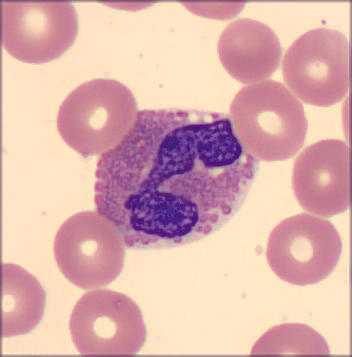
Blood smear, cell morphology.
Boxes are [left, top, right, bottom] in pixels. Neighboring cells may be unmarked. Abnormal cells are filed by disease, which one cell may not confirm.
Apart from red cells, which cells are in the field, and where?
Eosinophil: [93, 102, 258, 250]